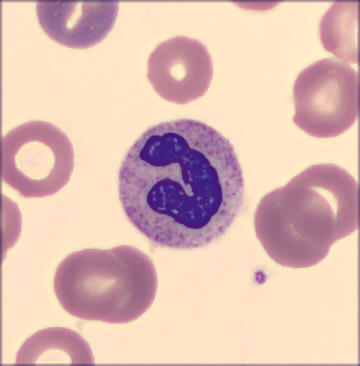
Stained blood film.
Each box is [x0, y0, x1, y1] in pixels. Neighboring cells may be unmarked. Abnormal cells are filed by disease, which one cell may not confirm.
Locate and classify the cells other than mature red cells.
Neutrophil: [117, 117, 247, 252]